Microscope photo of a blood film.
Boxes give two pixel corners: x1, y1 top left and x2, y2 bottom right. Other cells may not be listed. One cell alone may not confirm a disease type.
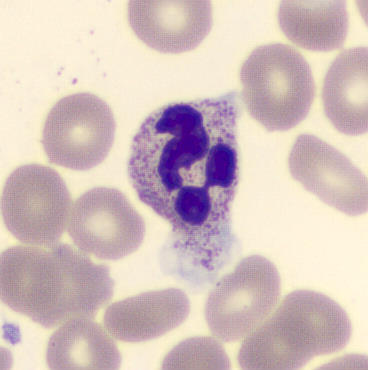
x1=127 y1=94 x2=244 y2=287: neutrophil